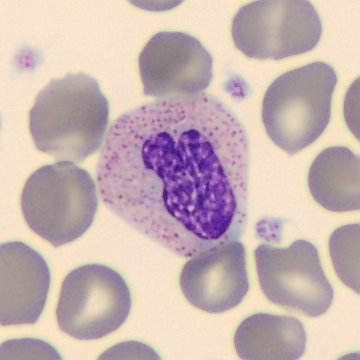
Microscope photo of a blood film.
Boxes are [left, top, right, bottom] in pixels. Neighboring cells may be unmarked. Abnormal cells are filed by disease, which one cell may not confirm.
[93, 92, 254, 260]: neutrophil